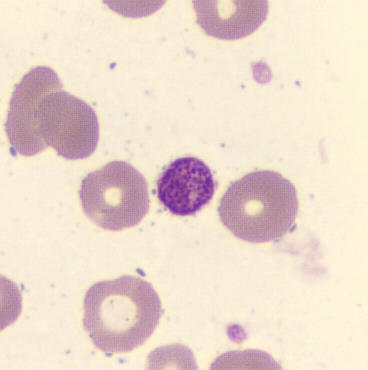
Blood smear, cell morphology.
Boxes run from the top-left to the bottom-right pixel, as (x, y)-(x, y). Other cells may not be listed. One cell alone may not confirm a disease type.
(153, 154)-(219, 219): giant platelet